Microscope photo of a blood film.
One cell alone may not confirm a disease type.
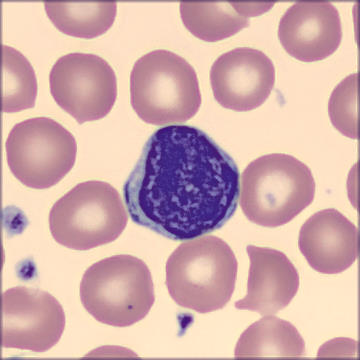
Chronic lymphocytic leukemia cell.